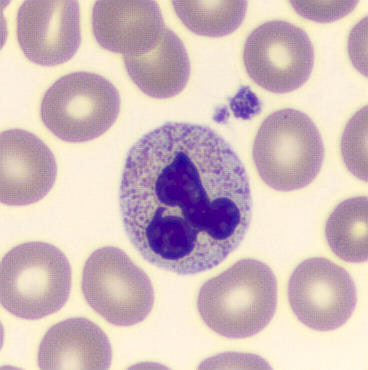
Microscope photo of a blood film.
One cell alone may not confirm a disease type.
Classified as a neutrophil.